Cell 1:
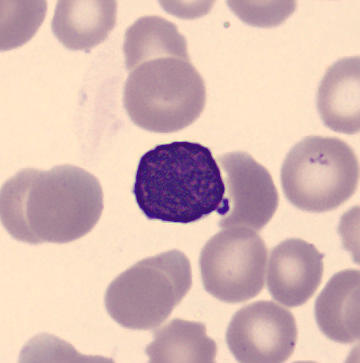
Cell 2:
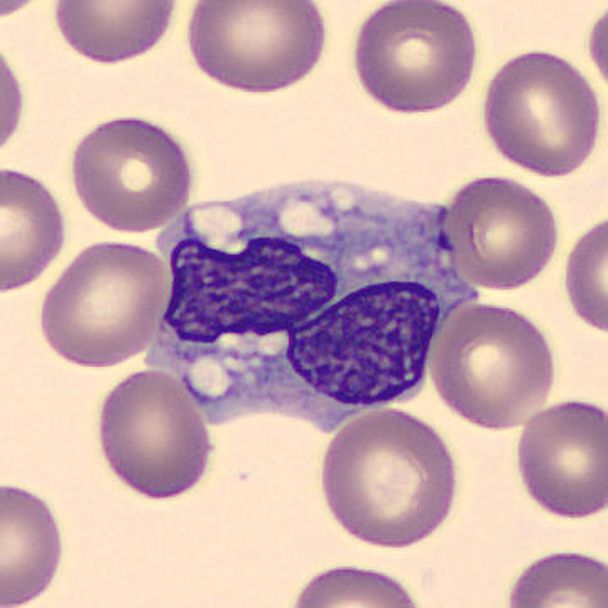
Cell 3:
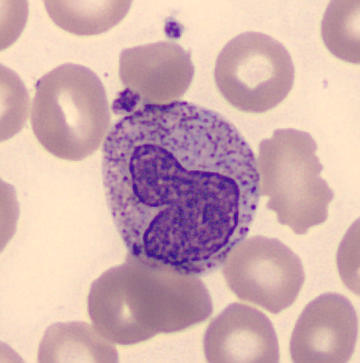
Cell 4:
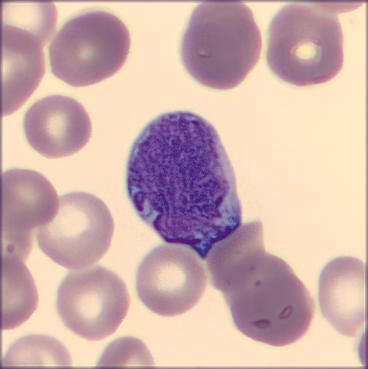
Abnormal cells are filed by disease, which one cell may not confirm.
Separate pictures from peripheral blood smears.
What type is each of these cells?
Cell 1: lymphocyte
Cell 2: monocyte
Cell 3: metamyelocyte
Cell 4: undifferentiated blast